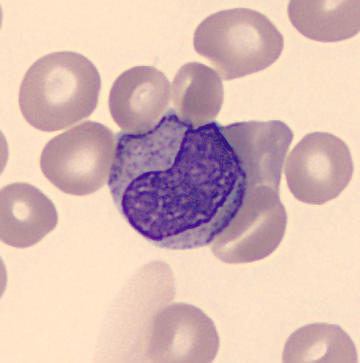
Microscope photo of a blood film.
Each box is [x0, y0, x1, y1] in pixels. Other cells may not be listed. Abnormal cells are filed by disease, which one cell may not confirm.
[107, 108, 256, 251]: metamyelocyte